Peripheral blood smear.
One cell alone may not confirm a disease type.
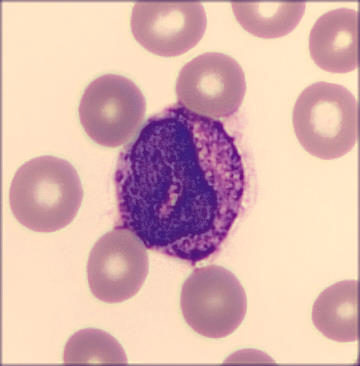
Cell type: basophil.